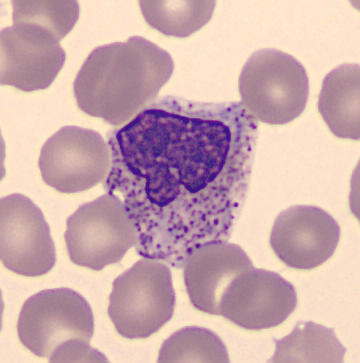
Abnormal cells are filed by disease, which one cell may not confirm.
Blood smear, cell morphology.
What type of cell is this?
Metamyelocyte.